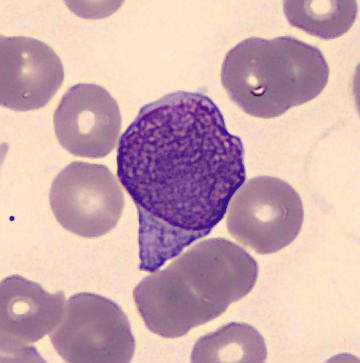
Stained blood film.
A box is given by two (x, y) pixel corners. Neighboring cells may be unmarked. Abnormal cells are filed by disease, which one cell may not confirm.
Myeloblast: (113, 88)-(248, 271)